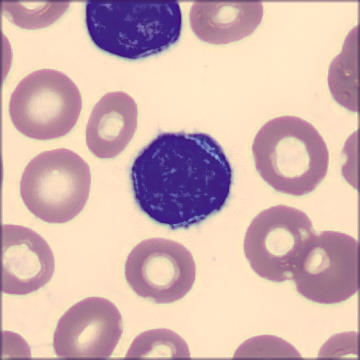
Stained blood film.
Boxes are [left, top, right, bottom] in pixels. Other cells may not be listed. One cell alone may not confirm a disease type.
Lymphocyte: [128, 128, 235, 231]